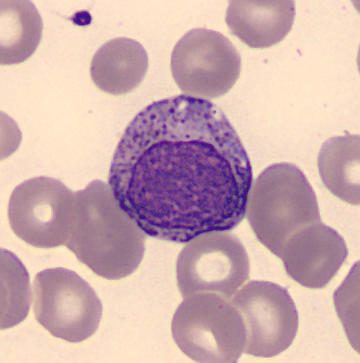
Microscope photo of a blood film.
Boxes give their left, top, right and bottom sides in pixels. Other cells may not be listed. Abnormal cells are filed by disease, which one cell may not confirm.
Myelocyte: left=105, top=93, right=254, bottom=245